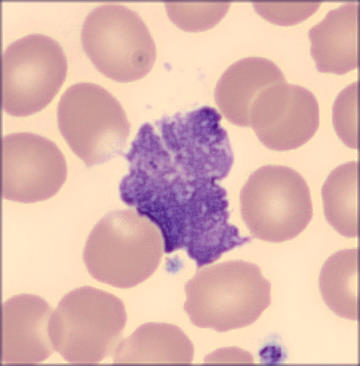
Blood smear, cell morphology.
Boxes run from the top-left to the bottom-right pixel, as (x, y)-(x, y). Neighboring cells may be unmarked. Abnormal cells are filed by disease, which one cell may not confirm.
(119, 104)-(239, 268): lysed cell